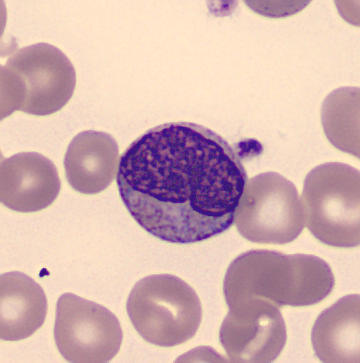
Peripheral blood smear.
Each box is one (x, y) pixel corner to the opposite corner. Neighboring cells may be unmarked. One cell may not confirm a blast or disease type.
(114, 119) to (248, 246): metamyelocyte